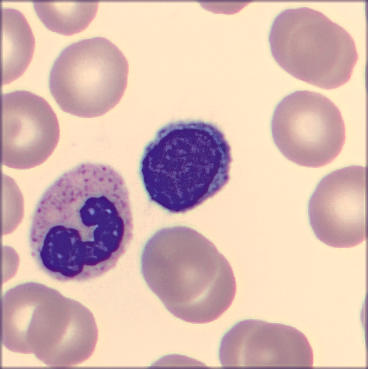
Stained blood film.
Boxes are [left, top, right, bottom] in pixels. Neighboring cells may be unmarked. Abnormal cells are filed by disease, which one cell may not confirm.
Neutrophil: [18, 133, 108, 271]
Lymphocyte: [137, 117, 232, 213]